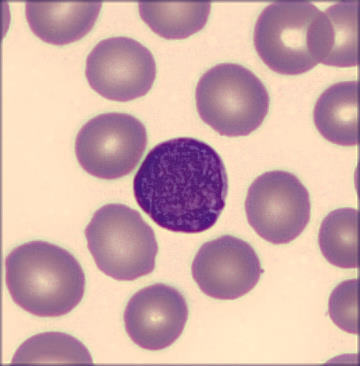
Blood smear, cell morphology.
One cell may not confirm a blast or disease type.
This is a follicular lymphoma cell.